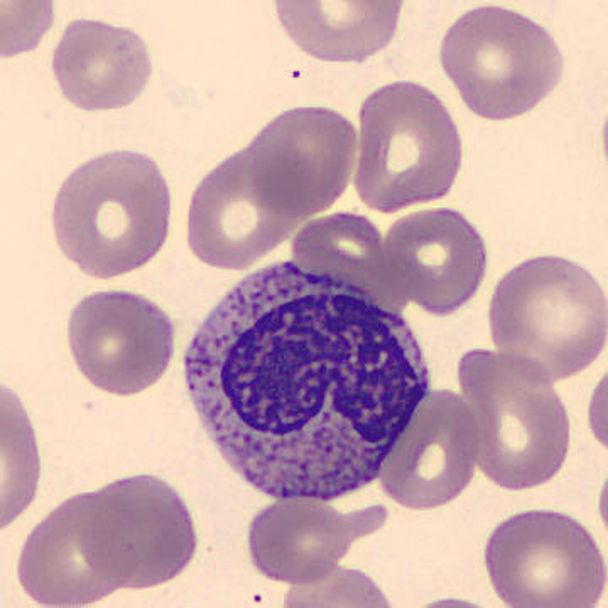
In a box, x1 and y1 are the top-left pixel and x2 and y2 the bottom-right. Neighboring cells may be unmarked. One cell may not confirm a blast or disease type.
Peripheral blood smear.
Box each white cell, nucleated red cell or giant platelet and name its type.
Metamyelocyte: x1=180 y1=254 x2=432 y2=503